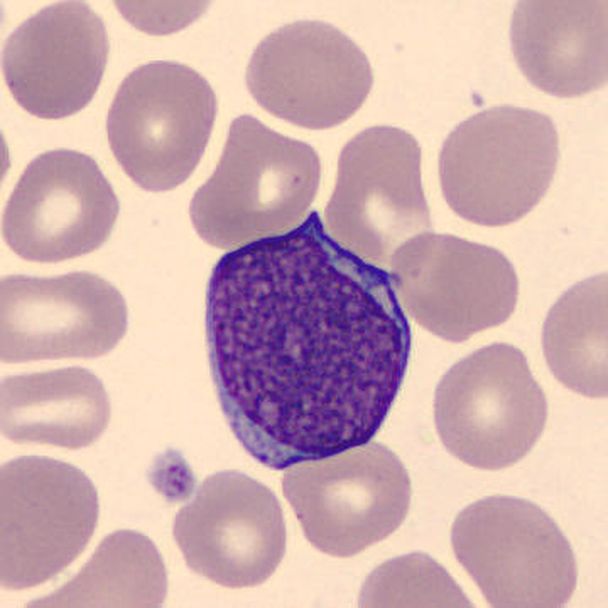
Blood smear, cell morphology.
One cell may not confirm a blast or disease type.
The cell is a myeloblast.